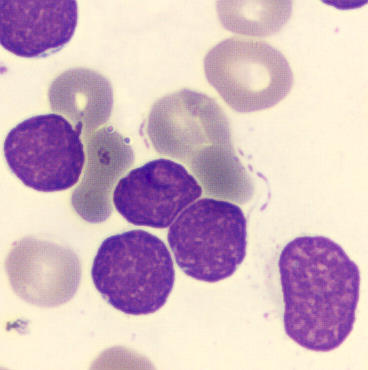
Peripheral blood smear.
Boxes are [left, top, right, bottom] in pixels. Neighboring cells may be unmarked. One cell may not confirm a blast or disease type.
[0, 99, 96, 195]: follicular lymphoma cell
[88, 228, 175, 315]: follicular lymphoma cell
[112, 158, 200, 228]: follicular lymphoma cell
[168, 197, 251, 284]: follicular lymphoma cell
[272, 232, 364, 353]: lysed cell
5 cells are marked: follicular lymphoma cell (4) and lysed cell (1).